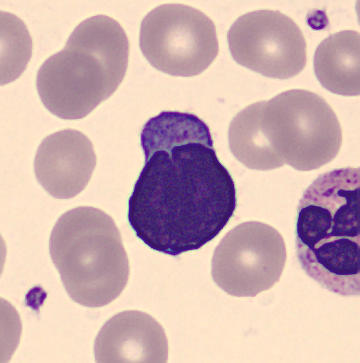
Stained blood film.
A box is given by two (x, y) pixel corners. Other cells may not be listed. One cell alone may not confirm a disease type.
(125, 111)-(237, 256): Sézary cell
(298, 156)-(357, 288): neutrophil